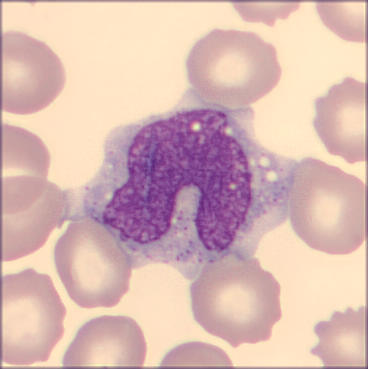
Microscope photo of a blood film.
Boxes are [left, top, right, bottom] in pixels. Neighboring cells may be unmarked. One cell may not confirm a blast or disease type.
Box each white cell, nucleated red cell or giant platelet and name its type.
Monocyte: [84, 88, 290, 280]